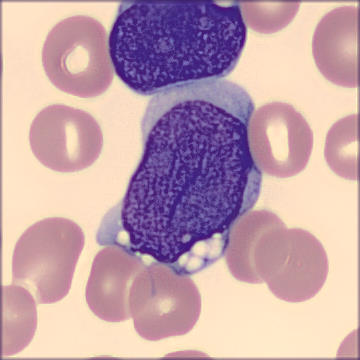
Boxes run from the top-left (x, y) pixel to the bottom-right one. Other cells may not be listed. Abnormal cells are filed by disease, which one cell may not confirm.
Microscope photo of a blood film.
Myeloblast: (106, 0) to (247, 98)
Myeloblast: (116, 80) to (263, 274)